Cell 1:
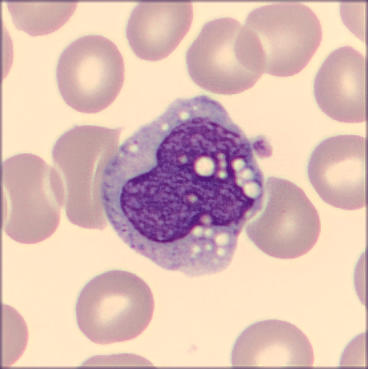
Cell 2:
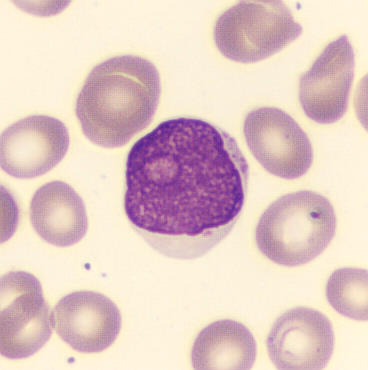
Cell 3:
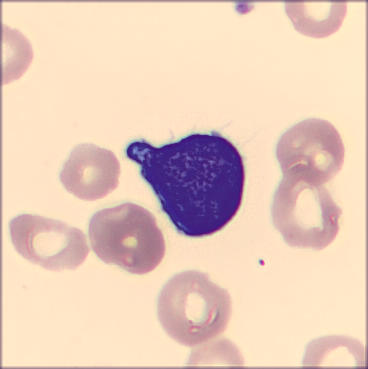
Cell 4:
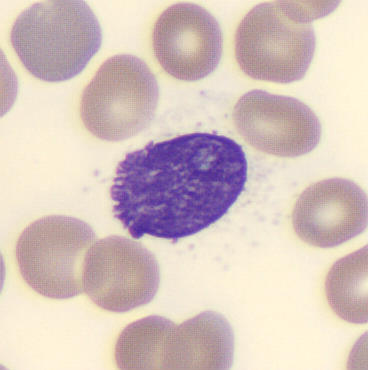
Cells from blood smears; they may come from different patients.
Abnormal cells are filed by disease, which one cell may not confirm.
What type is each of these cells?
Cell 1: monocyte
Cell 2: lymphoblast
Cell 3: lymphoblast
Cell 4: lysed cell